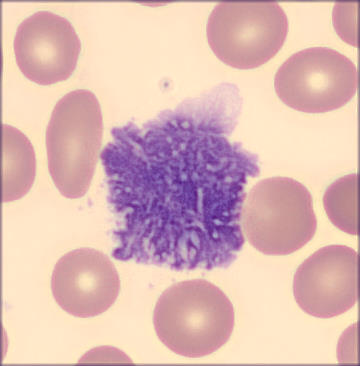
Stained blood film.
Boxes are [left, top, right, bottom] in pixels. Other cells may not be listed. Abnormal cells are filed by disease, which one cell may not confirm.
Lysed cell: [96, 99, 257, 276]